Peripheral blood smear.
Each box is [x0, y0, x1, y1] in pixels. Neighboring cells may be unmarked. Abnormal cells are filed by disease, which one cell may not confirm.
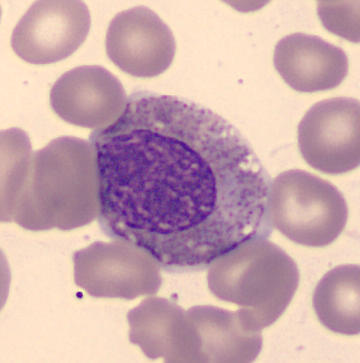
[87, 88, 267, 273]: myelocyte